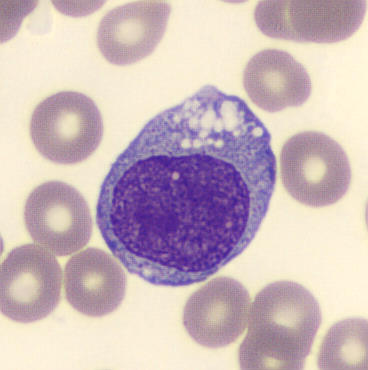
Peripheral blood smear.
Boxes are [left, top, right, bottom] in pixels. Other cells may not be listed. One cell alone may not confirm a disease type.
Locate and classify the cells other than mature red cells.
Monocyte: [95, 84, 276, 290]